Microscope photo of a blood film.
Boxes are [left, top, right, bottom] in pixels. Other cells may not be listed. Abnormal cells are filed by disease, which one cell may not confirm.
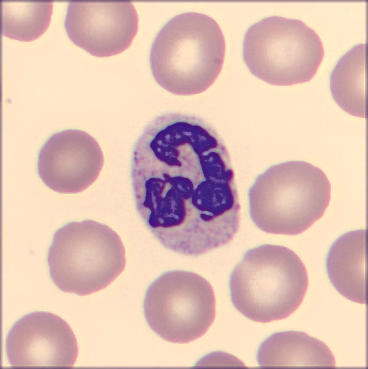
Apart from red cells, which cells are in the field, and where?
Neutrophil: [128, 108, 241, 256]